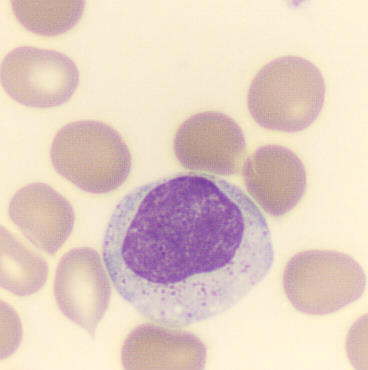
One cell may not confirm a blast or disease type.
Peripheral blood smear.
Classified as a large granular lymphocyte.